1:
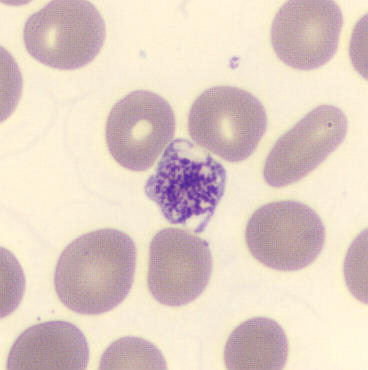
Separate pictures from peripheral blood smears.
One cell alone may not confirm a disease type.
Giant platelet.
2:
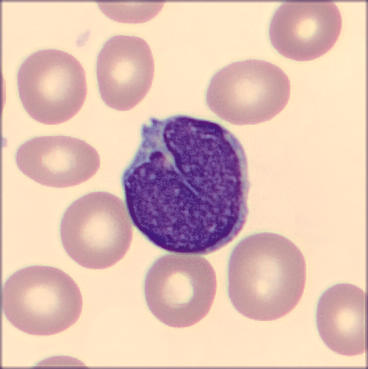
Lymphoblast.
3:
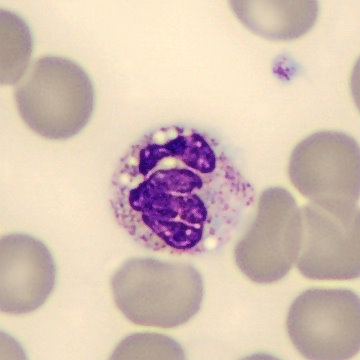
Neutrophil.
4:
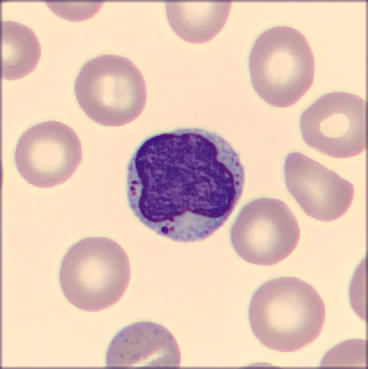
Large granular lymphocyte.
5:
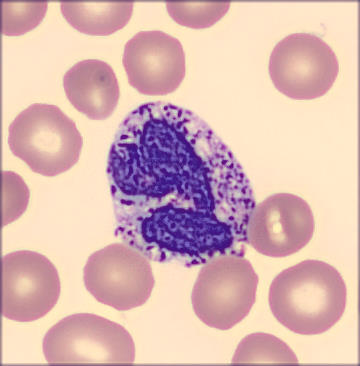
Basophil.
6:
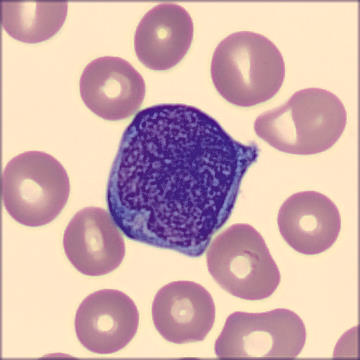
Acute promyelocytic leukemia (AML-M3) cell.